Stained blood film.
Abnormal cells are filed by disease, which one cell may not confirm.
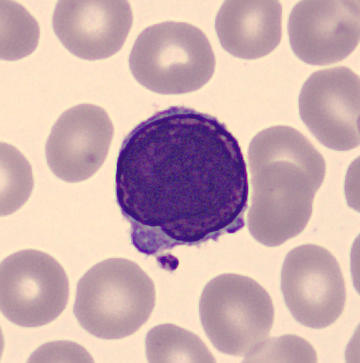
Sézary cell.